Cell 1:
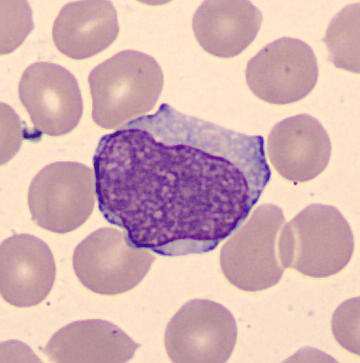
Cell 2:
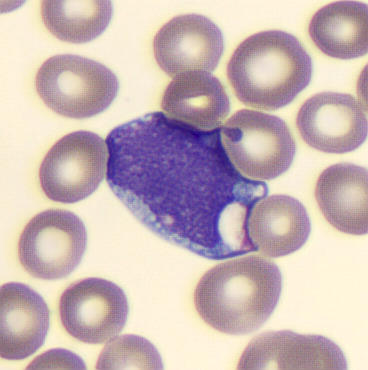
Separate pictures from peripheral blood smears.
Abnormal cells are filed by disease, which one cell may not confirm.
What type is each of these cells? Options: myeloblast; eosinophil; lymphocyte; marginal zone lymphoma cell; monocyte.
Cell 1: monocyte
Cell 2: myeloblast